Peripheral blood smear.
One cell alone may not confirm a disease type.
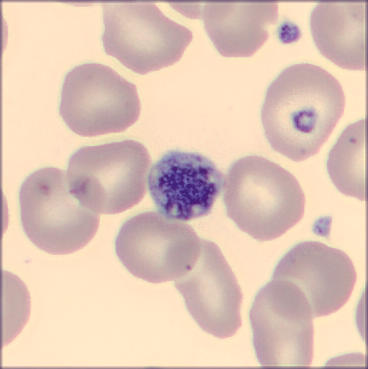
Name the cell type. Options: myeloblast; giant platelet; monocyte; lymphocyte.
The cell is a giant platelet.